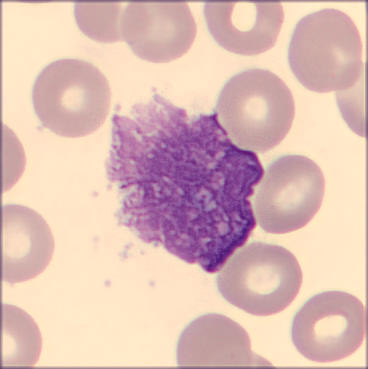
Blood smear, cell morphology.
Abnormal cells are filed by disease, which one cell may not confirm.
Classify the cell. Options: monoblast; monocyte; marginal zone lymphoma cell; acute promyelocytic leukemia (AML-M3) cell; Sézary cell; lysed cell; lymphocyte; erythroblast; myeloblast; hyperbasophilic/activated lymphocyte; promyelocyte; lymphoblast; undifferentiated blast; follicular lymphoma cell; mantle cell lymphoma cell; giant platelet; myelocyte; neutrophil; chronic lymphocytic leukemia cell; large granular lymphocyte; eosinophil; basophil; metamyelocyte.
Lysed cell.